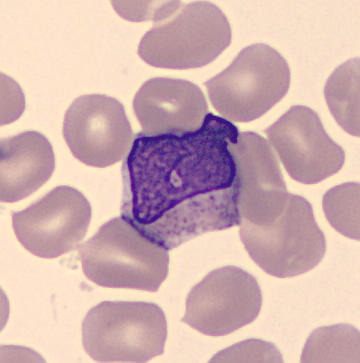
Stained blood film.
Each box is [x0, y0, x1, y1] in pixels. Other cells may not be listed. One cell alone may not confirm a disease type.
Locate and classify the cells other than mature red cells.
Metamyelocyte: [120, 110, 248, 251]